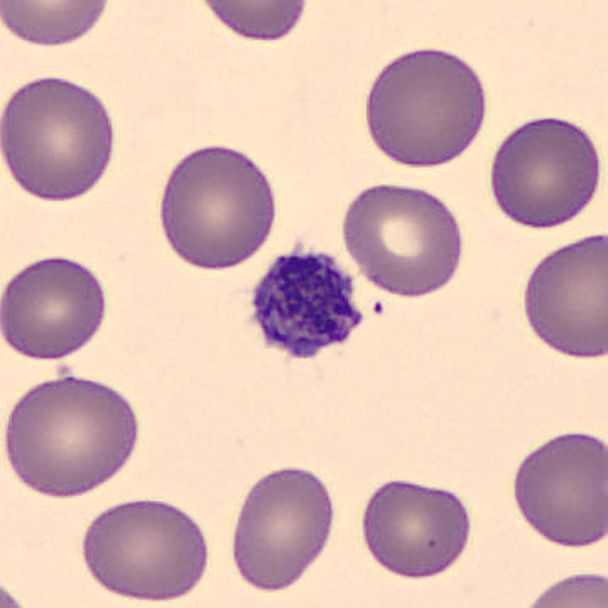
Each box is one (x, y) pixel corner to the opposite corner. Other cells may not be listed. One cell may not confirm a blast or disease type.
Stained blood film.
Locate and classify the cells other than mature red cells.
Giant platelet: (252, 252) to (360, 358)